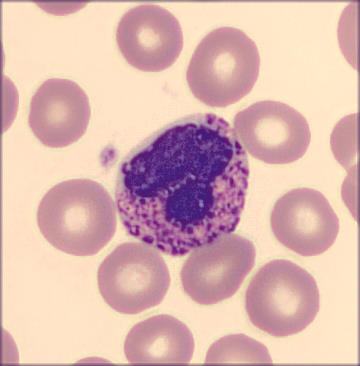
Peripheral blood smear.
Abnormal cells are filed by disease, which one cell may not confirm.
Cell type: basophil.